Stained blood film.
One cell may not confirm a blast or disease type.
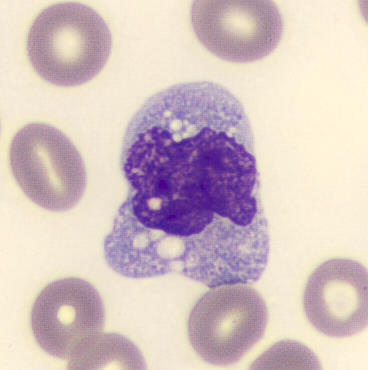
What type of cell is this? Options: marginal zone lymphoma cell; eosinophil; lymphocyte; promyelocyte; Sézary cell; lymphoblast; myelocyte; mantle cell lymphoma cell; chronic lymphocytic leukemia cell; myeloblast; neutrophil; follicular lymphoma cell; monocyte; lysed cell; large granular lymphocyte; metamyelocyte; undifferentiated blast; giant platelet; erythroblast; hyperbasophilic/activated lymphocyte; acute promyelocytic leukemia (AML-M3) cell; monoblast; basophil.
The cell is a monocyte.